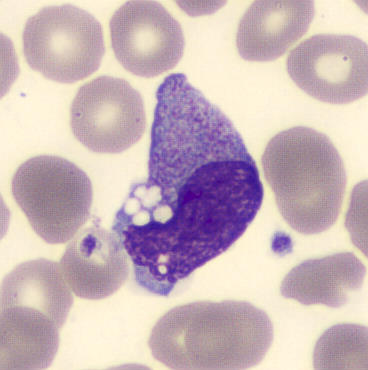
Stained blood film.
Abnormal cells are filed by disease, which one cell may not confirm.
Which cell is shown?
Monocyte.